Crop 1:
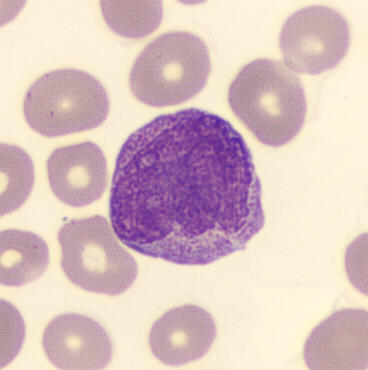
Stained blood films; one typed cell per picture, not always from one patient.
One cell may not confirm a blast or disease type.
Acute promyelocytic leukemia (AML-M3) cell.
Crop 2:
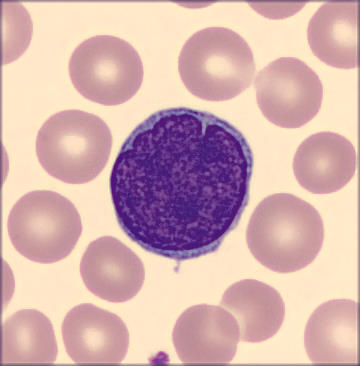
Sézary cell.
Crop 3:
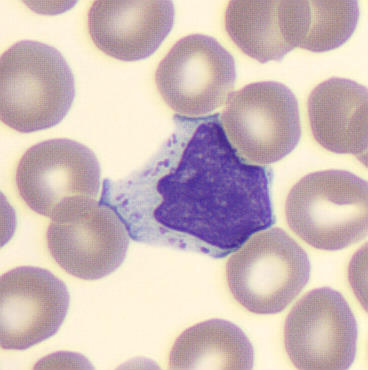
Large granular lymphocyte.
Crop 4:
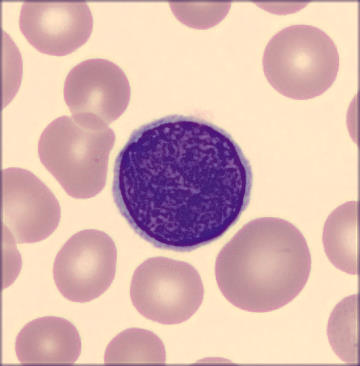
Sézary cell.
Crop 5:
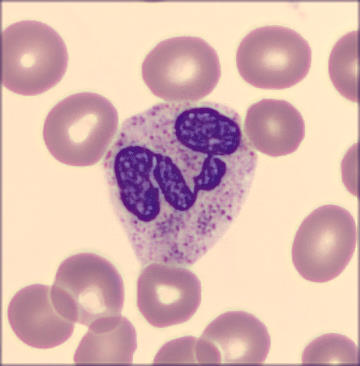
Neutrophil.
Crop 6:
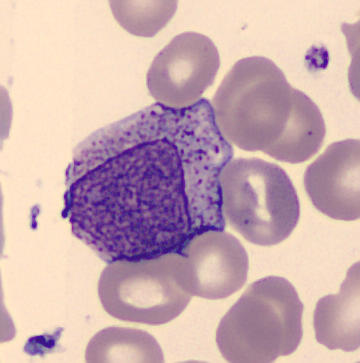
Myelocyte.
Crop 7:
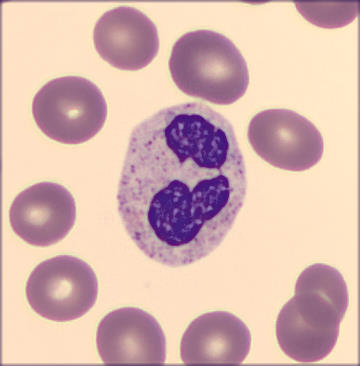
Neutrophil.